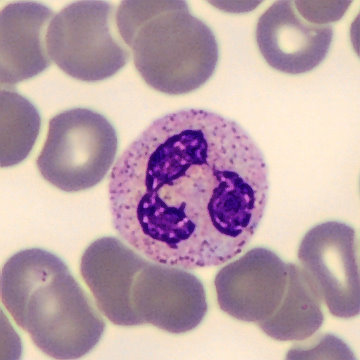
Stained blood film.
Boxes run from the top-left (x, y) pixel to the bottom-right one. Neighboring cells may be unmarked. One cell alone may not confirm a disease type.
Neutrophil: (106, 104) to (273, 270)